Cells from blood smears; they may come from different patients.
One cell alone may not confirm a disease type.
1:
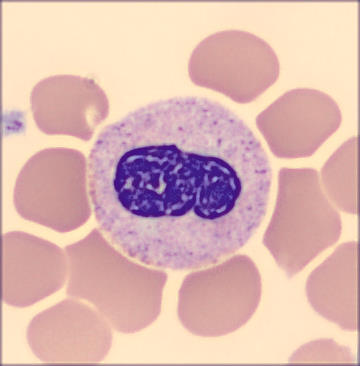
Neutrophil.
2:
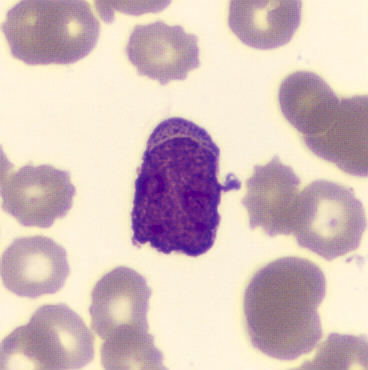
Acute promyelocytic leukemia (AML-M3) cell.
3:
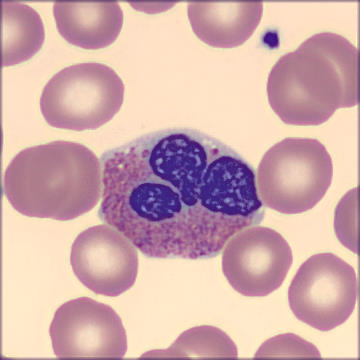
Eosinophil.